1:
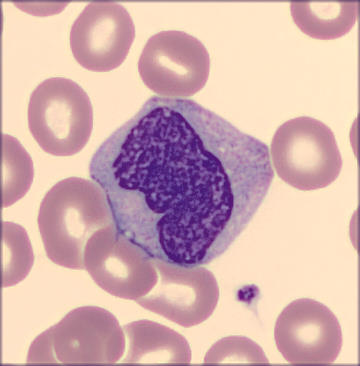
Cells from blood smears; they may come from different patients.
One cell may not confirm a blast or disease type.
Monocyte.
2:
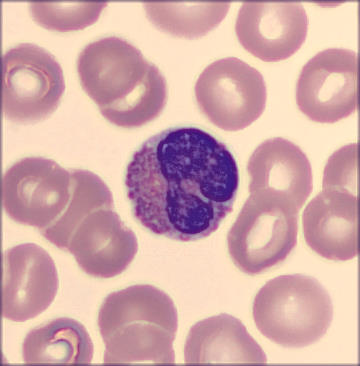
Eosinophil.
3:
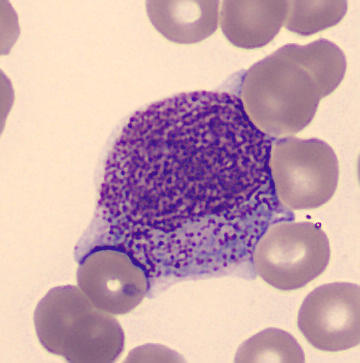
Promyelocyte.
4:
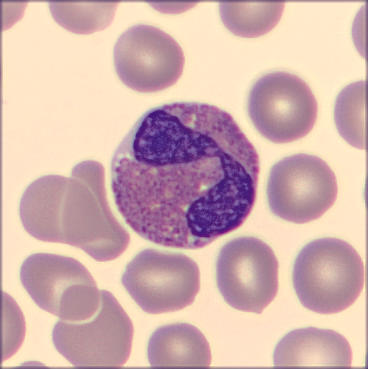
Eosinophil.
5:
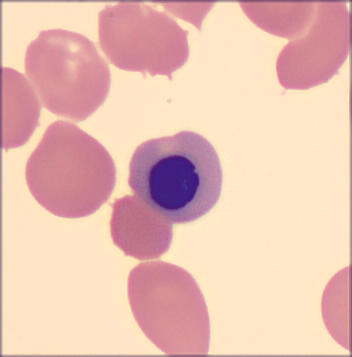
Erythroblast.
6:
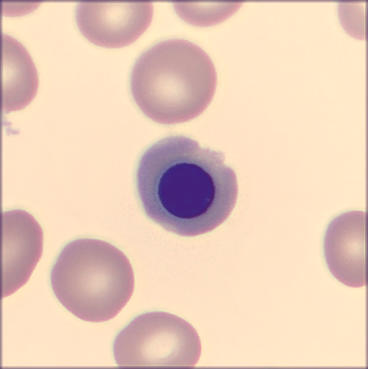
Erythroblast.
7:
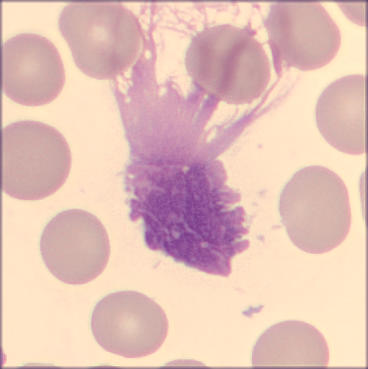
Lysed cell.
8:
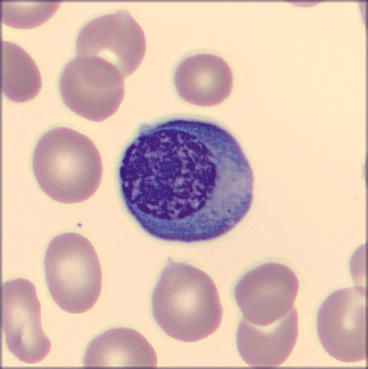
Erythroblast.